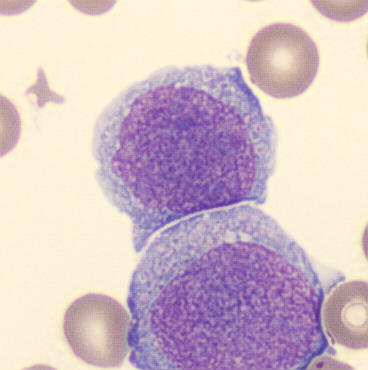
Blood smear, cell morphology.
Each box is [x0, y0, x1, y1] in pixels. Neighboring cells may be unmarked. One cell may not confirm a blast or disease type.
Monoblast: [91, 61, 276, 252]